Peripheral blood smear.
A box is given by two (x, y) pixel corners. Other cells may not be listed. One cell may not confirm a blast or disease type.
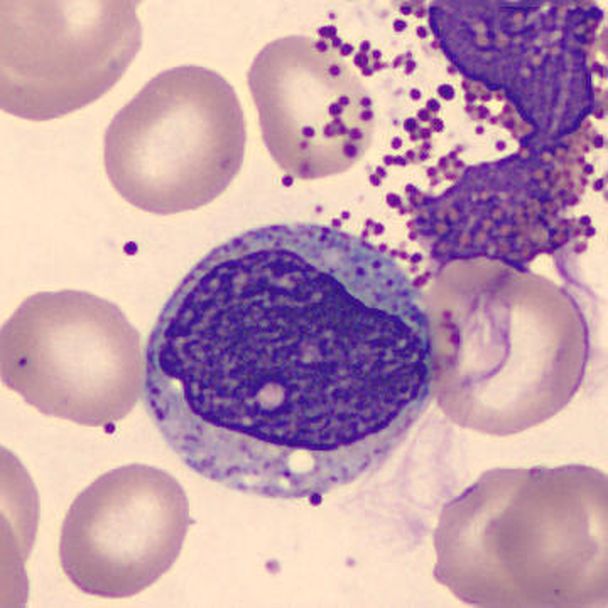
Large granular lymphocyte: (143, 222)-(435, 500)
Lysed cell: (412, 0)-(608, 272)